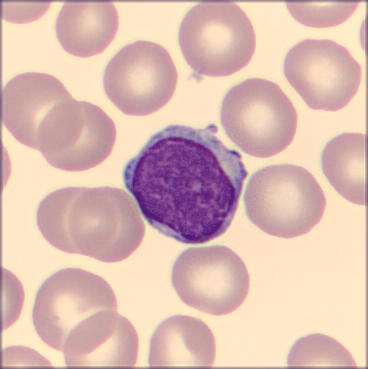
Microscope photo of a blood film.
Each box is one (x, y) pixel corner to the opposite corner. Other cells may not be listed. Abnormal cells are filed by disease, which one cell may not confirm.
(122, 122) to (247, 244): lymphocyte